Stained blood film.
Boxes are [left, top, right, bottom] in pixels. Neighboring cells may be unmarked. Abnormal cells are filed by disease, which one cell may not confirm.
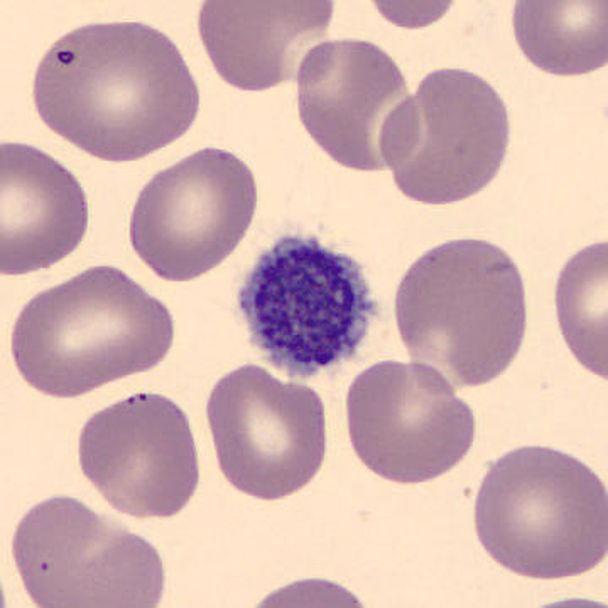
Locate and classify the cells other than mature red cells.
Giant platelet: [235, 233, 377, 377]